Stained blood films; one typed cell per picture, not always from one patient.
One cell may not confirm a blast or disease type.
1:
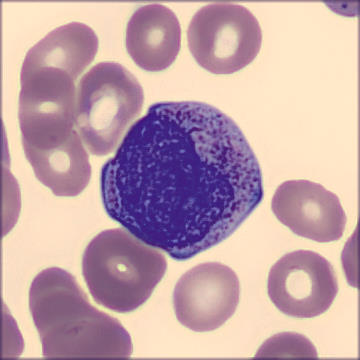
Acute promyelocytic leukemia (AML-M3) cell.
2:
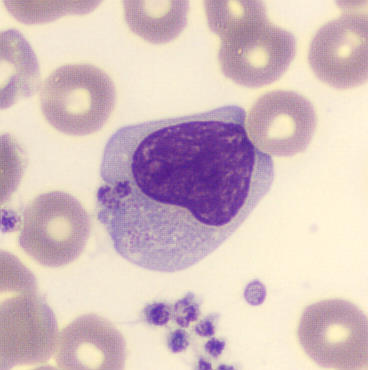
Hyperbasophilic/activated lymphocyte.
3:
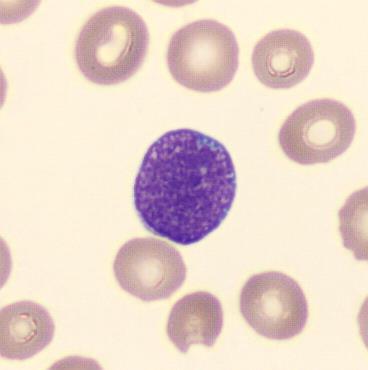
Lymphoblast.